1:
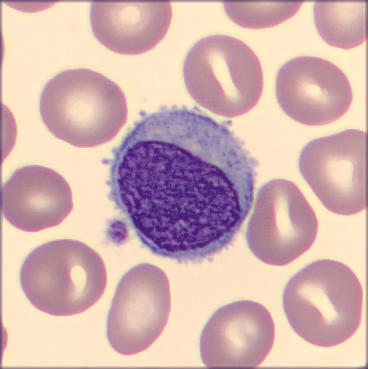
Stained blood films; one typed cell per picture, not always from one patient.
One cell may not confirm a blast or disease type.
Hyperbasophilic/activated lymphocyte.
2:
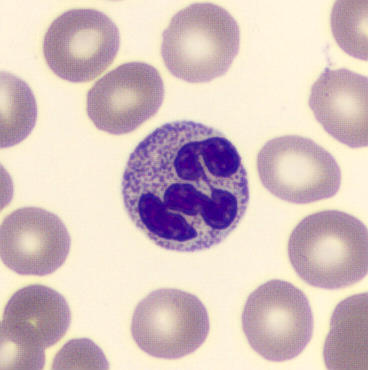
Neutrophil.
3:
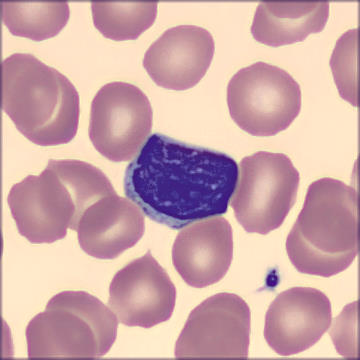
Chronic lymphocytic leukemia cell.
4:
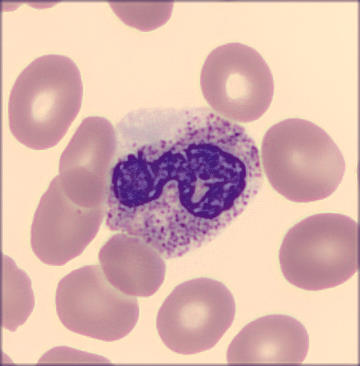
Neutrophil.